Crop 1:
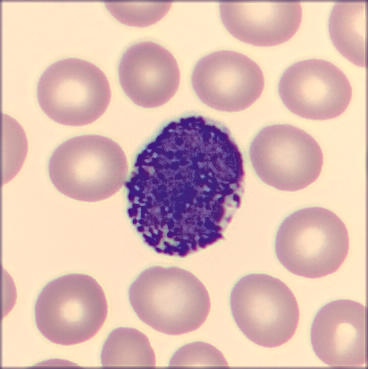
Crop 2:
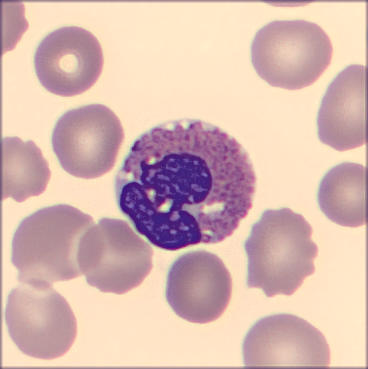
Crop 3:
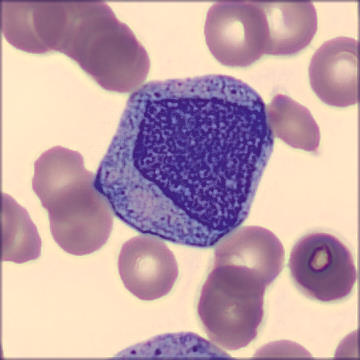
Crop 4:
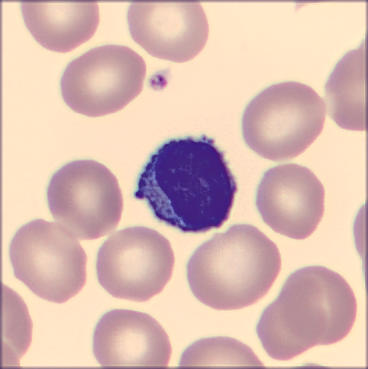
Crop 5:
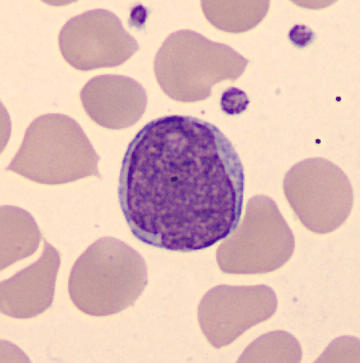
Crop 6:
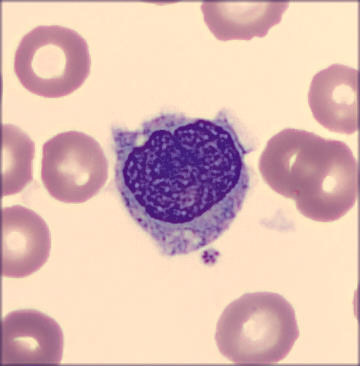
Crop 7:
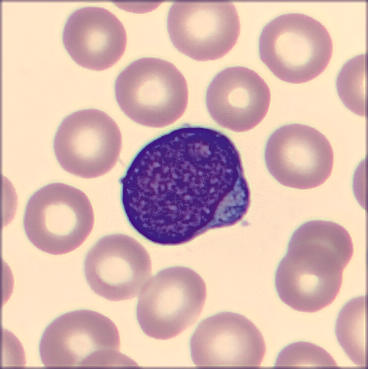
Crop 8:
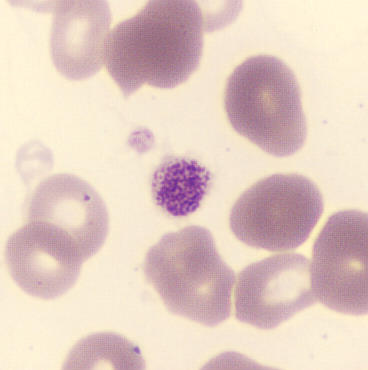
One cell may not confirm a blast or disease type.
Separate pictures from peripheral blood smears.
Crop 1: basophil
Crop 2: eosinophil
Crop 3: acute promyelocytic leukemia (AML-M3) cell
Crop 4: lymphocyte
Crop 5: mantle cell lymphoma cell
Crop 6: monocyte
Crop 7: lymphoblast
Crop 8: giant platelet